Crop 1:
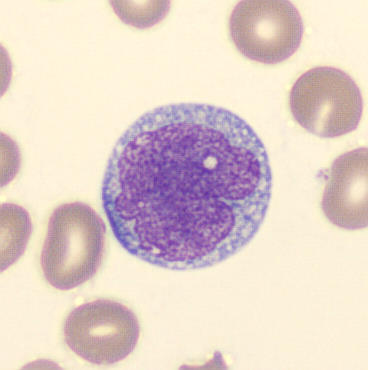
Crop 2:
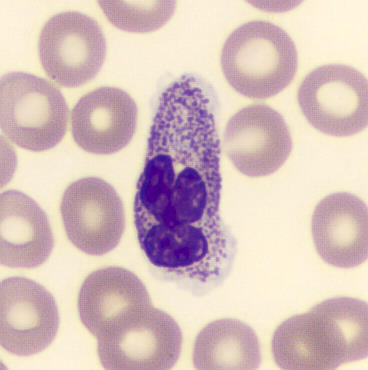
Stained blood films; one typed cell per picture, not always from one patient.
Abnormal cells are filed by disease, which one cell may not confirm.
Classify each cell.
Crop 1: monoblast
Crop 2: neutrophil